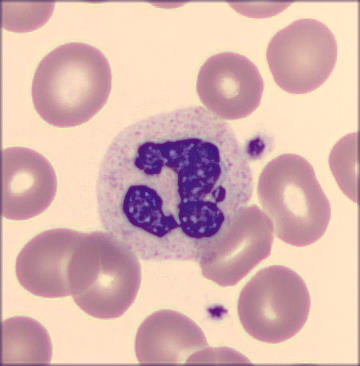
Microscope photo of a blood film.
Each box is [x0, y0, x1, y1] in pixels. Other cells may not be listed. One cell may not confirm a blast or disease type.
Neutrophil: [93, 105, 253, 262]